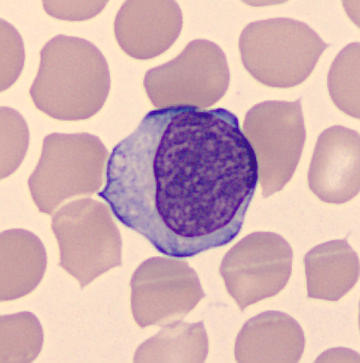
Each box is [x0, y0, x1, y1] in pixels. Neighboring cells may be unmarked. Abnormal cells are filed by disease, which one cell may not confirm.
Blood smear, cell morphology.
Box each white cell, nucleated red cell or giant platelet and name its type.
Hyperbasophilic/activated lymphocyte: [100, 100, 257, 259]